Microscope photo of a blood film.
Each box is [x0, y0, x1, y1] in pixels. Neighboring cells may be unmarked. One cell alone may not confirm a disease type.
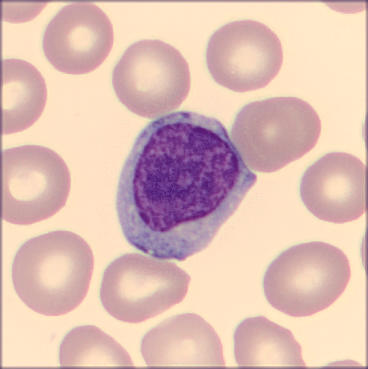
Lymphocyte: [114, 109, 255, 262]